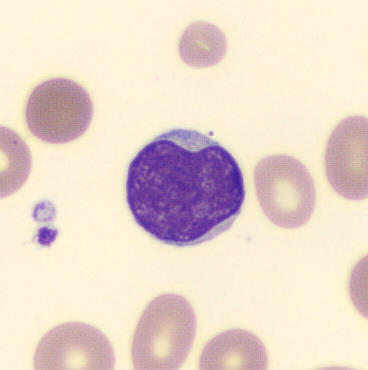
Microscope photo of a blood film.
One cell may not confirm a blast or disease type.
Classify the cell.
This is a mantle cell lymphoma cell.